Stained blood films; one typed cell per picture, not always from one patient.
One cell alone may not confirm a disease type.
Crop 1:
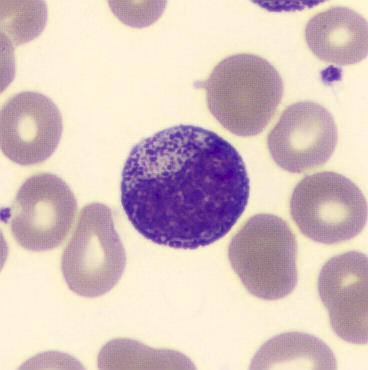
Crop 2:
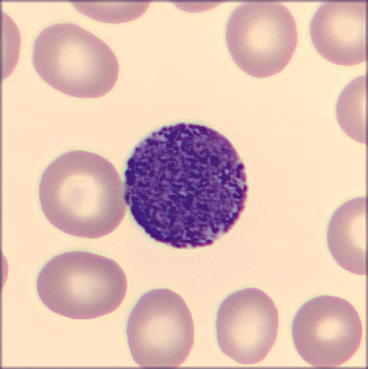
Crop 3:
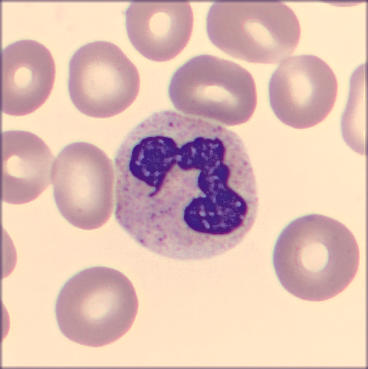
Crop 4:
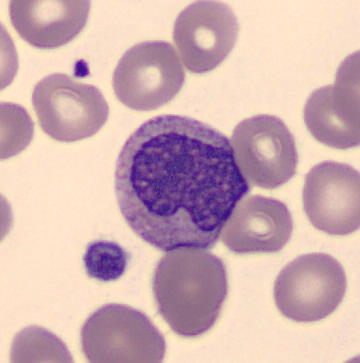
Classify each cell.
Crop 1: myelocyte
Crop 2: basophil
Crop 3: neutrophil
Crop 4: metamyelocyte